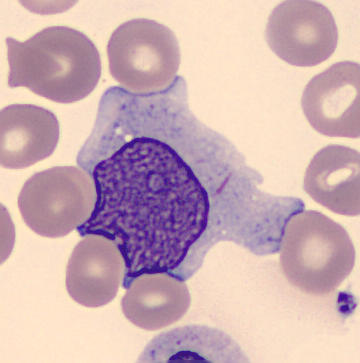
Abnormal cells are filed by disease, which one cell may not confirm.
Microscope photo of a blood film.
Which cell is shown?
The cell is a myeloblast.